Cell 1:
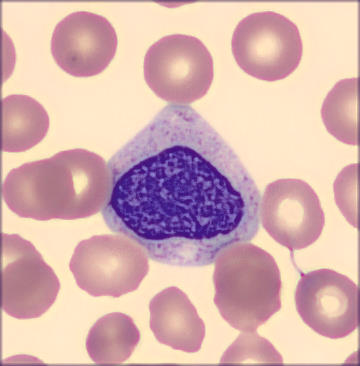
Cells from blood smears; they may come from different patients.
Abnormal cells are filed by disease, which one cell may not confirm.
Myelocyte.
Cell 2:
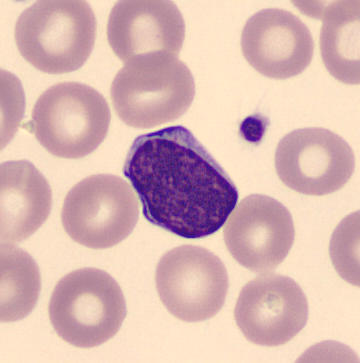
Chronic lymphocytic leukemia cell.
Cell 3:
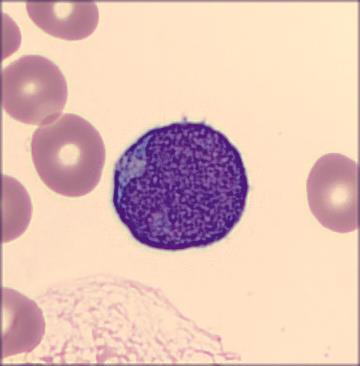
Lymphoblast.